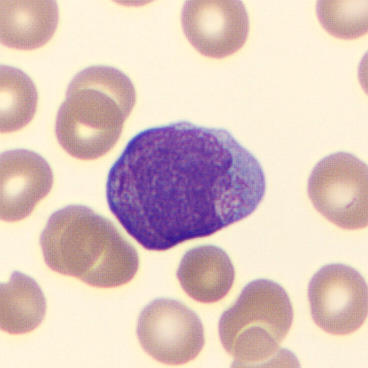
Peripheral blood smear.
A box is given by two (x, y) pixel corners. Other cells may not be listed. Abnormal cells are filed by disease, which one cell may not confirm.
Acute promyelocytic leukemia (AML-M3) cell: (102, 116)-(270, 252)